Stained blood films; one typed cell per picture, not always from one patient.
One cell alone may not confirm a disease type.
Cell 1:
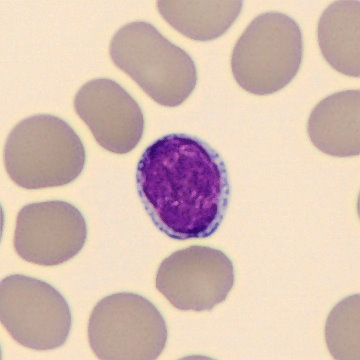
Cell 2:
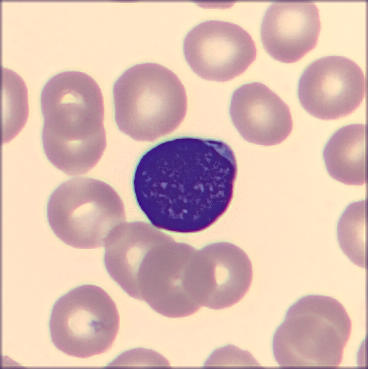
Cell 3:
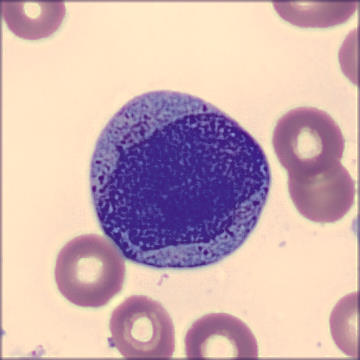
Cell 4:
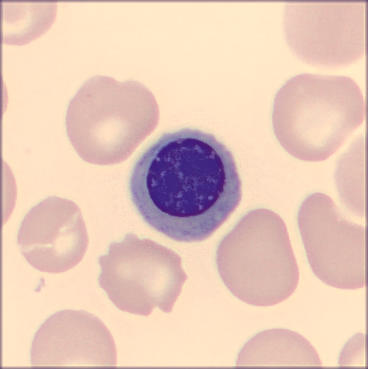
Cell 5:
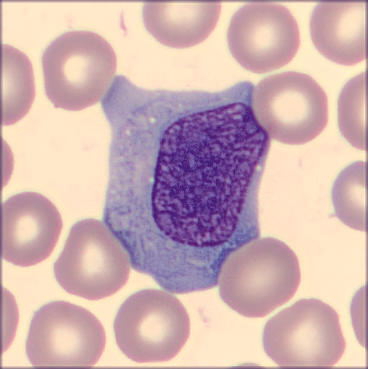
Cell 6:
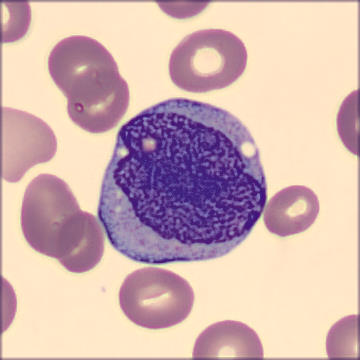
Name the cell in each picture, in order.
Cell 1: chronic lymphocytic leukemia cell
Cell 2: lymphoblast
Cell 3: acute promyelocytic leukemia (AML-M3) cell
Cell 4: erythroblast
Cell 5: hyperbasophilic/activated lymphocyte
Cell 6: acute promyelocytic leukemia (AML-M3) cell